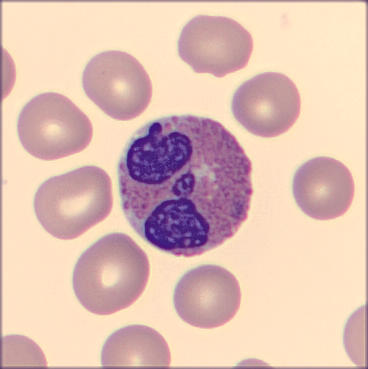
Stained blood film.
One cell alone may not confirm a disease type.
The cell is an eosinophil.